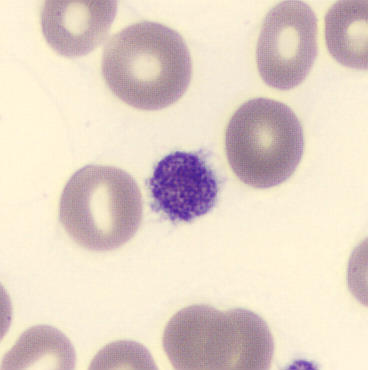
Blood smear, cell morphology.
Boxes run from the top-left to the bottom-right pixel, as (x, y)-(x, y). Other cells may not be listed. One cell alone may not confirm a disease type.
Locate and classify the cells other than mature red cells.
Giant platelet: (145, 146)-(221, 227)